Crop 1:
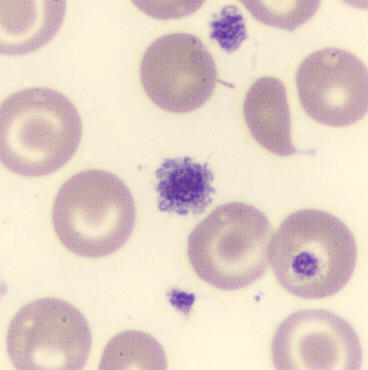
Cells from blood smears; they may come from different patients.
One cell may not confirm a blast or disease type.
Giant platelet.
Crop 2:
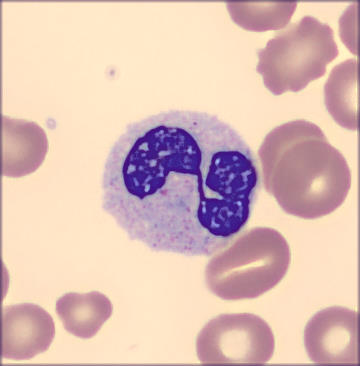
Neutrophil.
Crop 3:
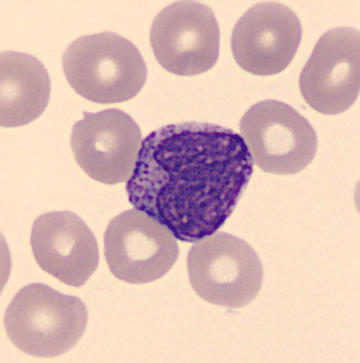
Metamyelocyte.
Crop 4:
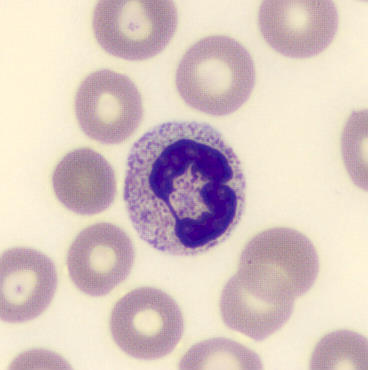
Neutrophil.
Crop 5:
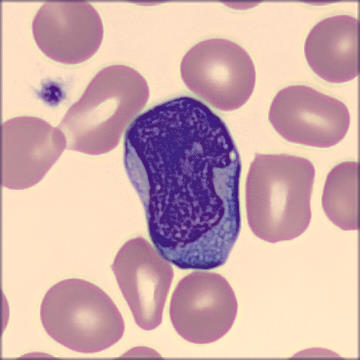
Chronic lymphocytic leukemia cell.
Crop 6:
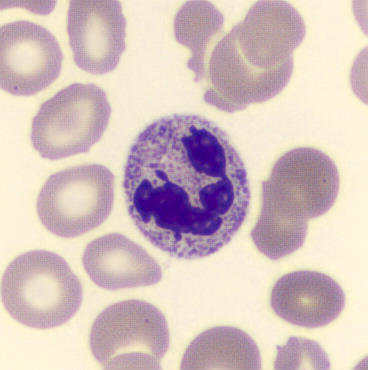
Neutrophil.
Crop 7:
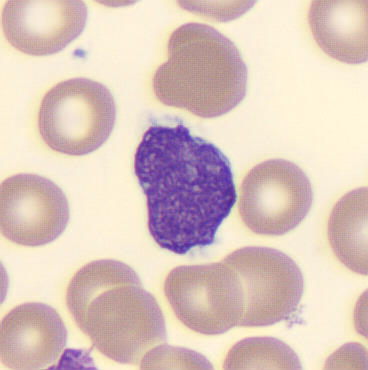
Lymphoblast.
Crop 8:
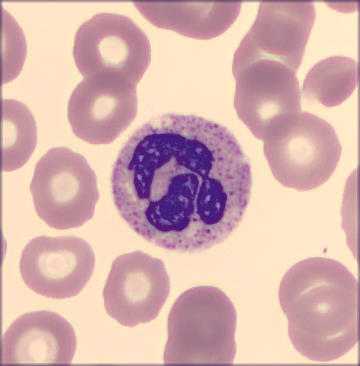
Neutrophil.